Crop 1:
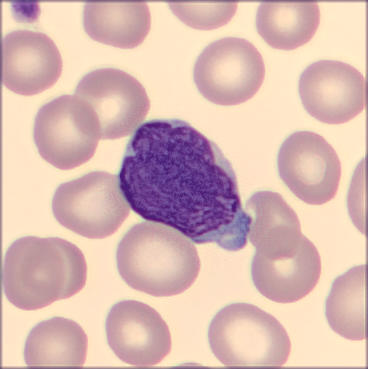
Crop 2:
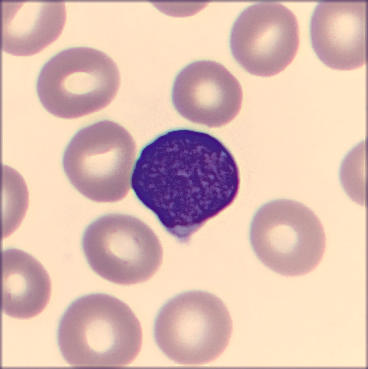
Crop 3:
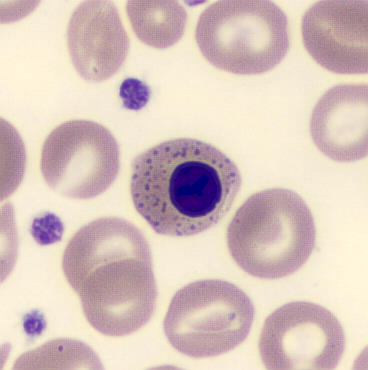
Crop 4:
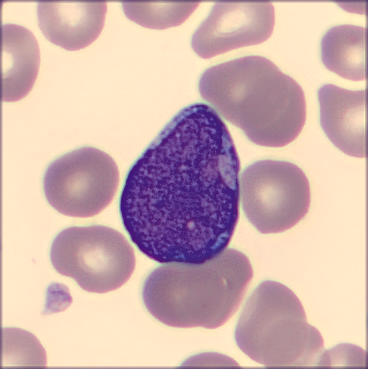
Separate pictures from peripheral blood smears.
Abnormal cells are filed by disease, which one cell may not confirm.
Crop 1: Sézary cell
Crop 2: lymphoblast
Crop 3: erythroblast
Crop 4: myeloblast